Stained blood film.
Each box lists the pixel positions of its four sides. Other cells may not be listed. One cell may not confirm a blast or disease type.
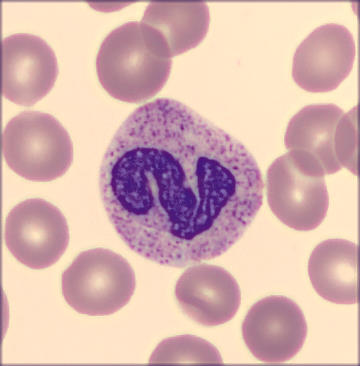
left=96, top=98, right=264, bottom=269: neutrophil